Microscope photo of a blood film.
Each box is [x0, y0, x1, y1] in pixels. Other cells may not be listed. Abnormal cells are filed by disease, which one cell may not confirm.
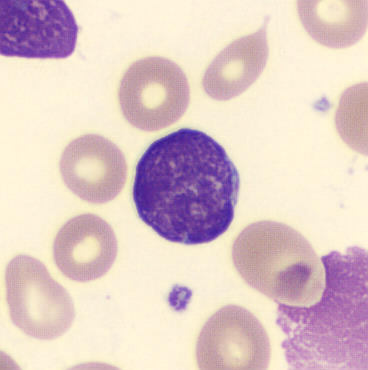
Mantle cell lymphoma cell: [129, 124, 243, 249]
Lysed cell: [258, 267, 368, 359]